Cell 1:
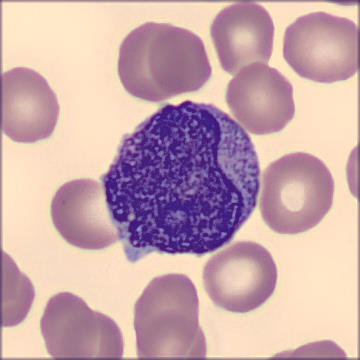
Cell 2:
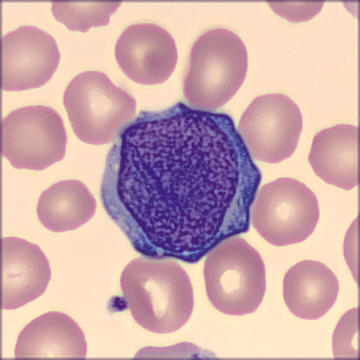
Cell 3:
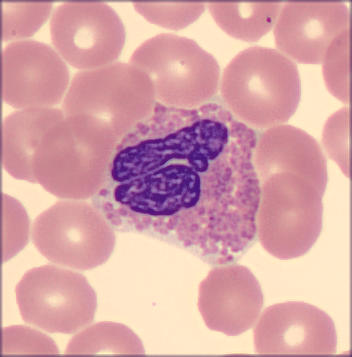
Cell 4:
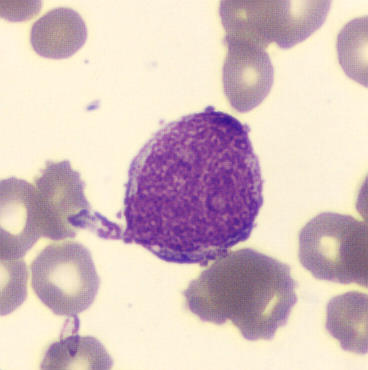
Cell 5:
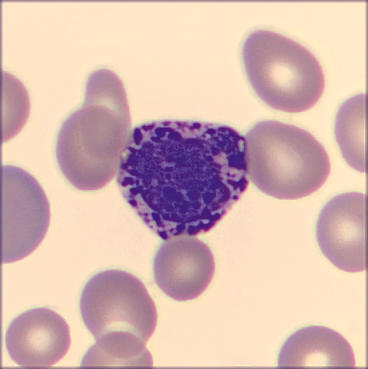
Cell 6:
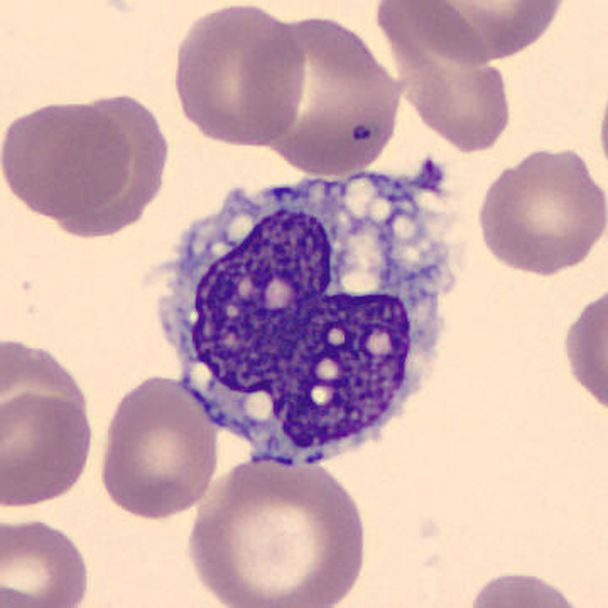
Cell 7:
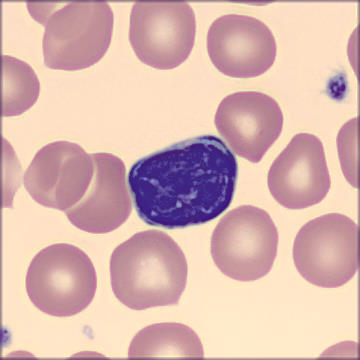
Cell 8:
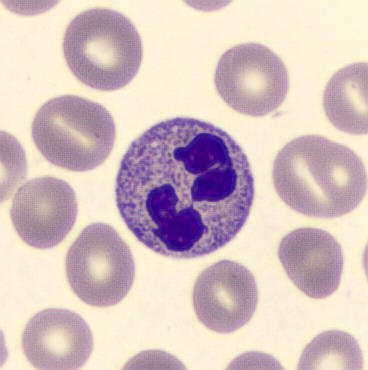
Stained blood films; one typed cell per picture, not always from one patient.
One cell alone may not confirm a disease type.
Cell 1: acute promyelocytic leukemia (AML-M3) cell
Cell 2: lymphoblast
Cell 3: eosinophil
Cell 4: acute promyelocytic leukemia (AML-M3) cell
Cell 5: basophil
Cell 6: monocyte
Cell 7: chronic lymphocytic leukemia cell
Cell 8: neutrophil